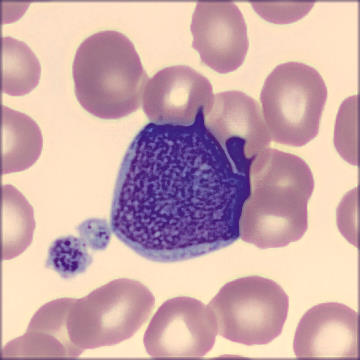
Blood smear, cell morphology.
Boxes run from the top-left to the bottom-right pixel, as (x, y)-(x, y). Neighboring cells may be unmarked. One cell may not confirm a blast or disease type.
(108, 112)-(259, 265): myeloblast